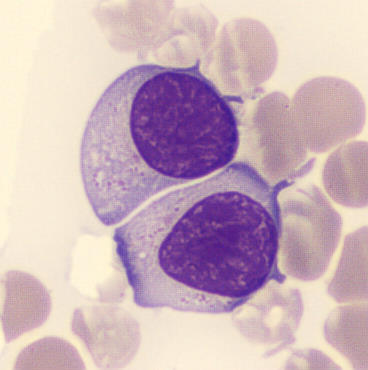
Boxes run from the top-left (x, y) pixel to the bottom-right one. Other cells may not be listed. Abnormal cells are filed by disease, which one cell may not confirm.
Microscope photo of a blood film.
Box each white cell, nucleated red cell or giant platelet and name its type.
Hyperbasophilic/activated lymphocyte: (79, 64) to (241, 228)
Hyperbasophilic/activated lymphocyte: (111, 164) to (282, 315)